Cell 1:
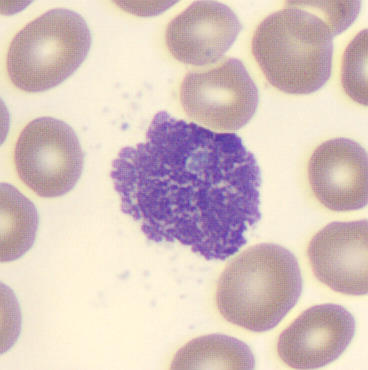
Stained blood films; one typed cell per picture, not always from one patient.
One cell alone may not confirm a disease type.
Lysed cell.
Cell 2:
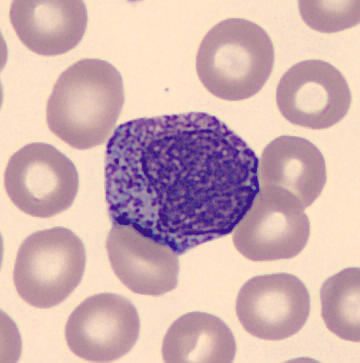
Promyelocyte.
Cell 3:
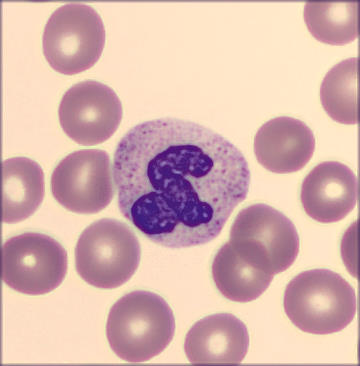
Neutrophil.
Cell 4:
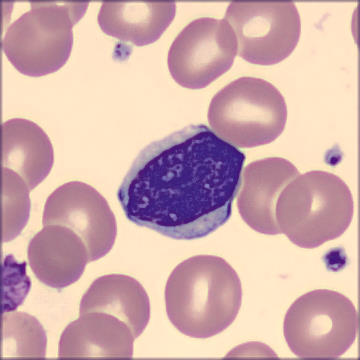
Chronic lymphocytic leukemia cell.
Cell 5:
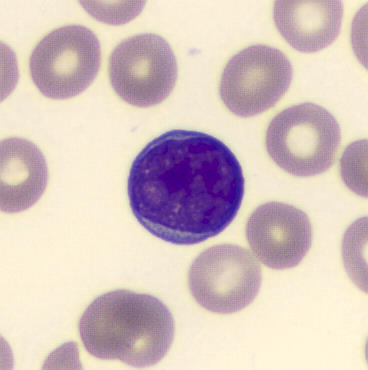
Lymphocyte.
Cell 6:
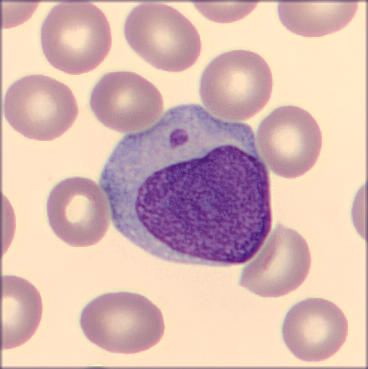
Myeloblast.
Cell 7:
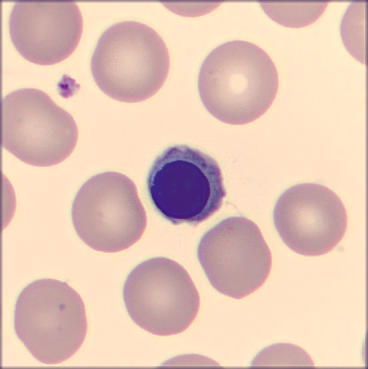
Erythroblast.
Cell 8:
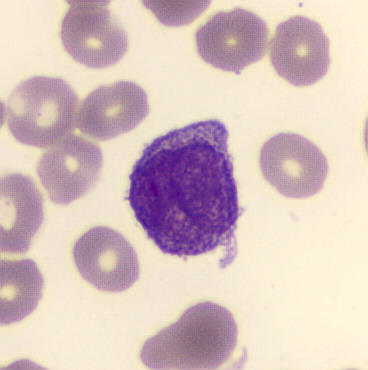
Acute promyelocytic leukemia (AML-M3) cell.